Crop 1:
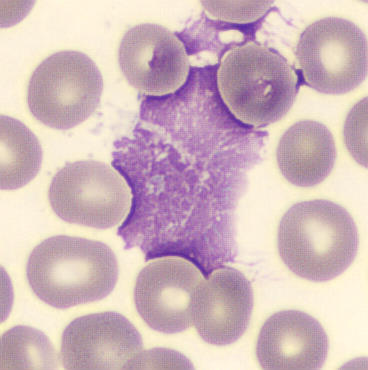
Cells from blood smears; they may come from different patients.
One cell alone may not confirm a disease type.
Lysed cell.
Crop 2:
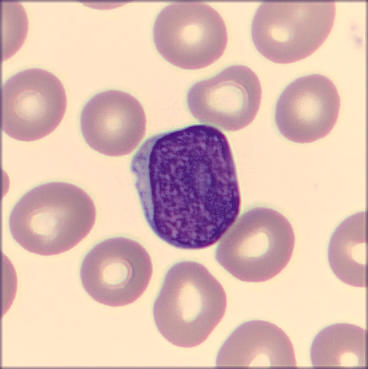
Lymphoblast.
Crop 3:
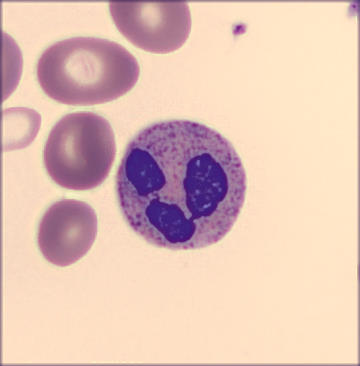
Neutrophil.
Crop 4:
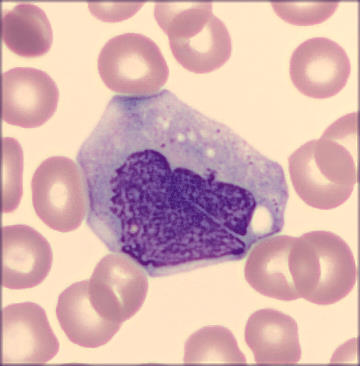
Monocyte.
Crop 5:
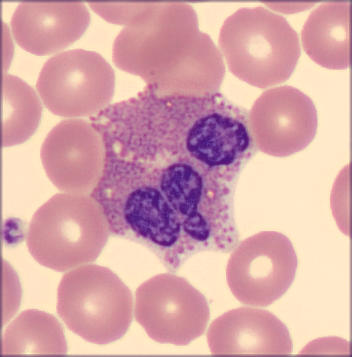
Eosinophil.
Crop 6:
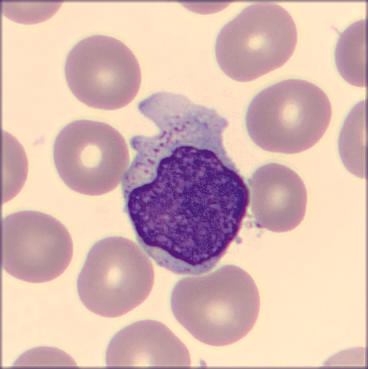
Large granular lymphocyte.